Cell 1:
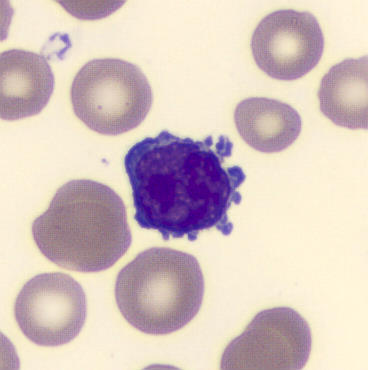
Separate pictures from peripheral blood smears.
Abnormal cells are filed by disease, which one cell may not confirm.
Lymphocyte.
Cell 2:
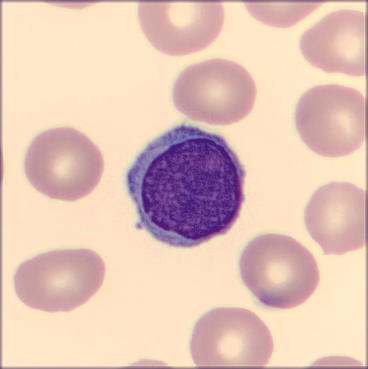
Lymphocyte.
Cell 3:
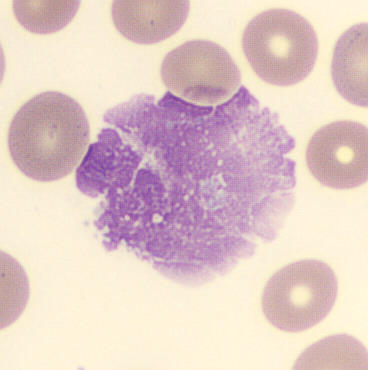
Lysed cell.